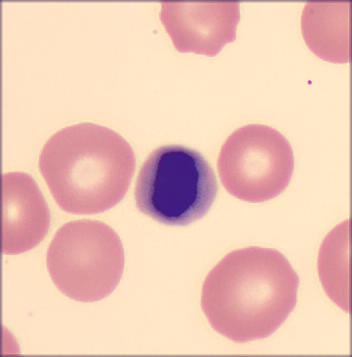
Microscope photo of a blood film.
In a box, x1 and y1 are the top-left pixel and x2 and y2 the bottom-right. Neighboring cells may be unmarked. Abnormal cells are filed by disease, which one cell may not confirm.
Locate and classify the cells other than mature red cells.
Erythroblast: x1=134 y1=143 x2=217 y2=226